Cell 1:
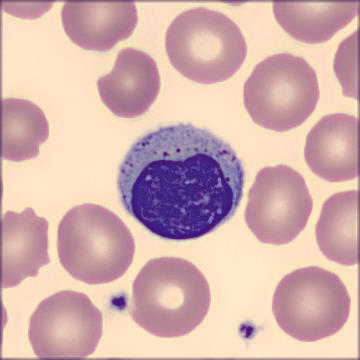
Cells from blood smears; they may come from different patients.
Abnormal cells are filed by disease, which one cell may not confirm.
Large granular lymphocyte.
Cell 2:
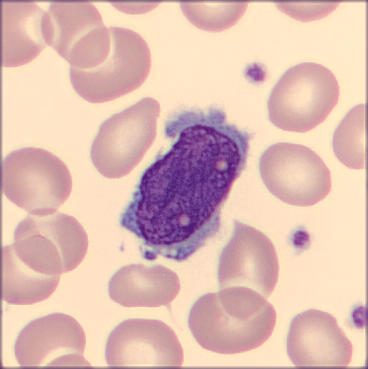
Sézary cell.